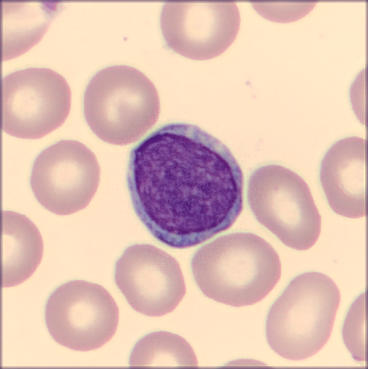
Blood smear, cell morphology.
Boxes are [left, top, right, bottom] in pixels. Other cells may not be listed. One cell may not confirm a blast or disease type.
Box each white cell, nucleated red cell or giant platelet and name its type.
Lymphocyte: [126, 121, 244, 249]